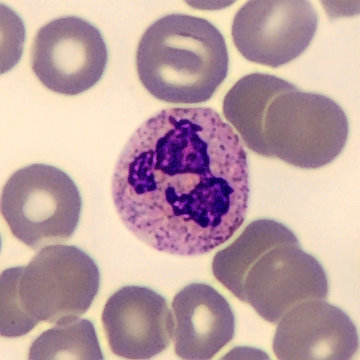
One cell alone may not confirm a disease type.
Stained blood film.
The cell is a neutrophil.